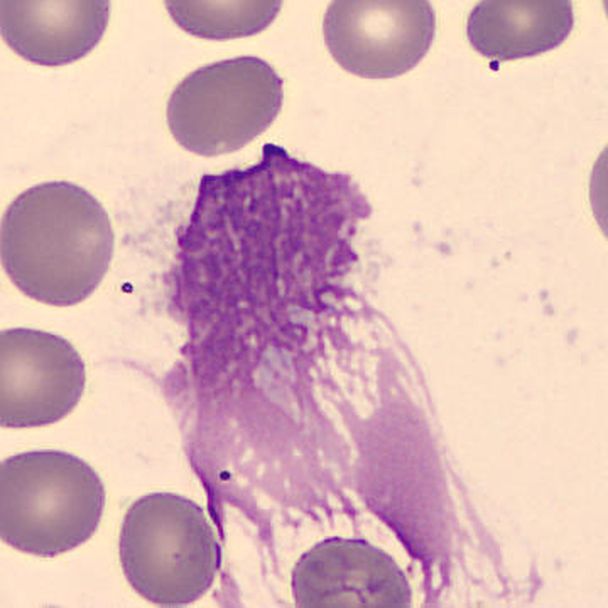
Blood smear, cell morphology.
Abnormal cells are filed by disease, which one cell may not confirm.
Lysed cell.